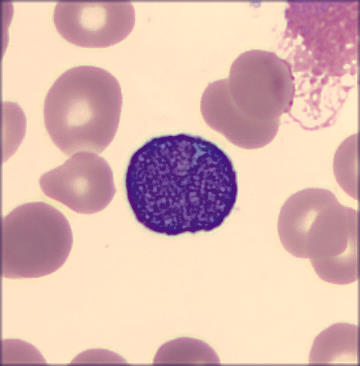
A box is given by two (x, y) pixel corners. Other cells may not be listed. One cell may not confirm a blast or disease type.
Microscope photo of a blood film.
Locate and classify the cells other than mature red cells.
Lymphoblast: (123, 131)-(238, 238)